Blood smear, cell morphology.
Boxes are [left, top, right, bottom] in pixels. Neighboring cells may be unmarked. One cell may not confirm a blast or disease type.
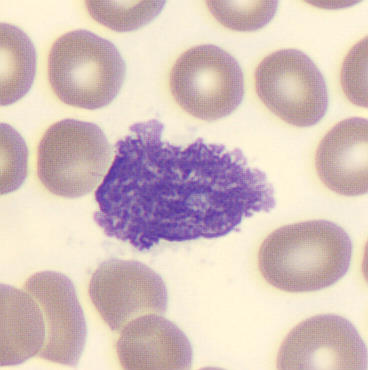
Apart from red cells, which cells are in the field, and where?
Lysed cell: [90, 117, 274, 256]